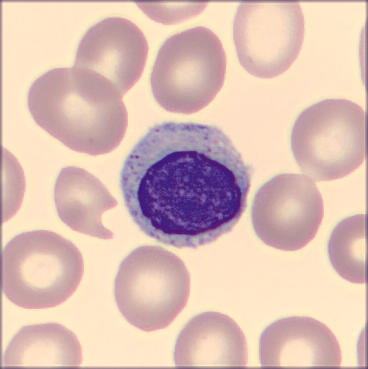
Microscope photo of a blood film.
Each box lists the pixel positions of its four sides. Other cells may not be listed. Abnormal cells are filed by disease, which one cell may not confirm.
Large granular lymphocyte: left=119, top=120, right=252, bottom=250